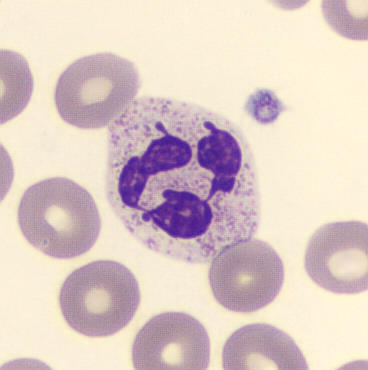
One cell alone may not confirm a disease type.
Microscope photo of a blood film.
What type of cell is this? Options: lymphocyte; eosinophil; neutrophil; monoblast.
Neutrophil.